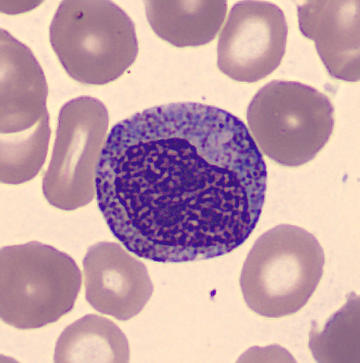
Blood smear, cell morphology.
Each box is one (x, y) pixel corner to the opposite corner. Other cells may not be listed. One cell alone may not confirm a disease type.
Promyelocyte: (91, 99) to (270, 265)